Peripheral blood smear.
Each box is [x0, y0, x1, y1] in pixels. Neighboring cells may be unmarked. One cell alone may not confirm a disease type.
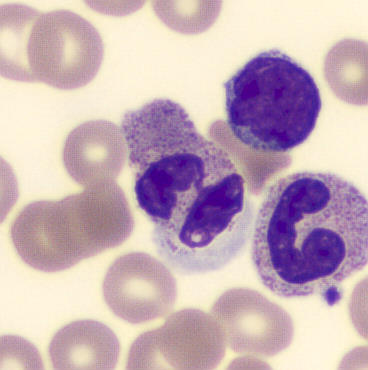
Neutrophil: [126, 101, 252, 276]
Lymphocyte: [221, 47, 321, 166]
Neutrophil: [249, 170, 367, 299]
3 cells are marked: neutrophil (2) and lymphocyte (1).